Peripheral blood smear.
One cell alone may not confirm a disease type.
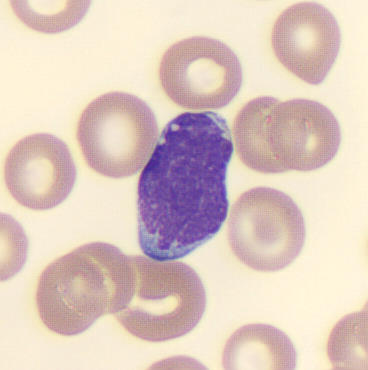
The cell is a lymphoblast.